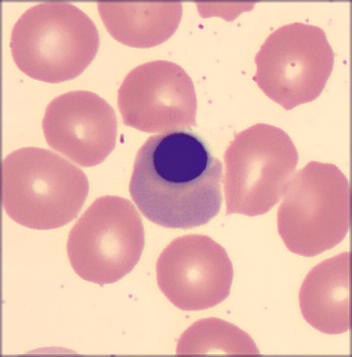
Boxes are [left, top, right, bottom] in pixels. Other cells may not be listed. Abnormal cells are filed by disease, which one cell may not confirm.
Peripheral blood smear.
[128, 129, 223, 229]: erythroblast